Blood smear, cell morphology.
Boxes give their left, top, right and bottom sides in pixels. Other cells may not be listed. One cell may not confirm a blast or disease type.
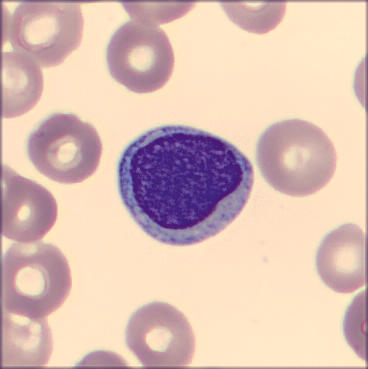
left=115, top=122, right=255, bottom=248: lymphocyte